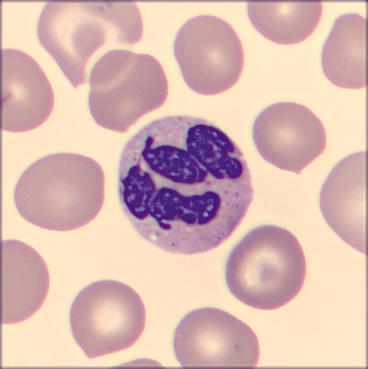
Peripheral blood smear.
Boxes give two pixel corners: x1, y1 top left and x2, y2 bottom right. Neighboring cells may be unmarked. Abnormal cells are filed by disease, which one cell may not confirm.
Neutrophil: x1=114 y1=114 x2=254 y2=257